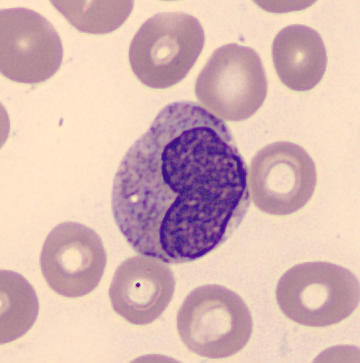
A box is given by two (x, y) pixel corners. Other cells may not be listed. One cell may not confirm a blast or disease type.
Peripheral blood smear.
Metamyelocyte: (109, 102)-(252, 265)